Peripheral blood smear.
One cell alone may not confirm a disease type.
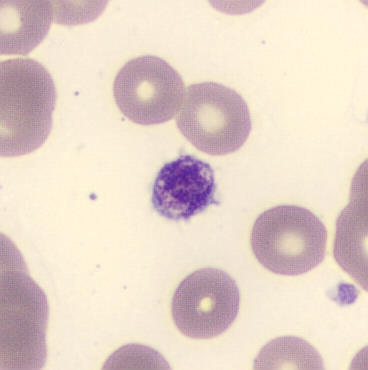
Giant platelet.